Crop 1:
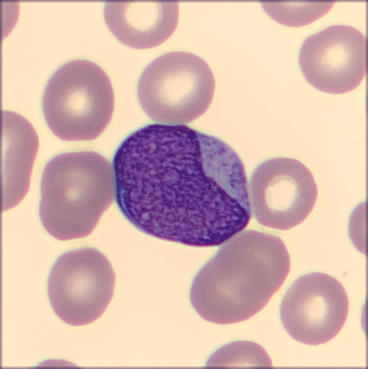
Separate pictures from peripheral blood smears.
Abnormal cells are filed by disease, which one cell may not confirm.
Myeloblast.
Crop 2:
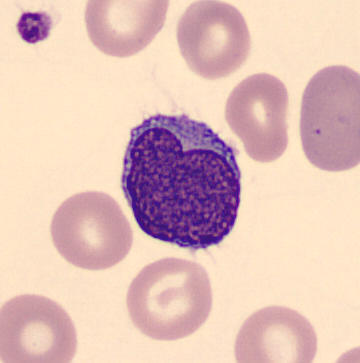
Marginal zone lymphoma cell.
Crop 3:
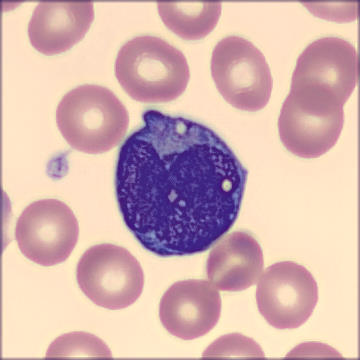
Acute promyelocytic leukemia (AML-M3) cell.
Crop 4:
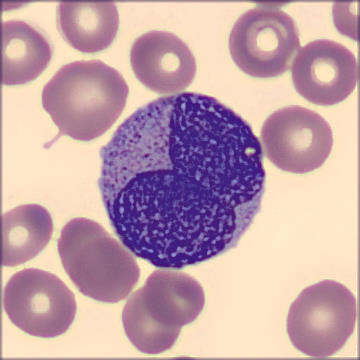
Acute promyelocytic leukemia (AML-M3) cell.